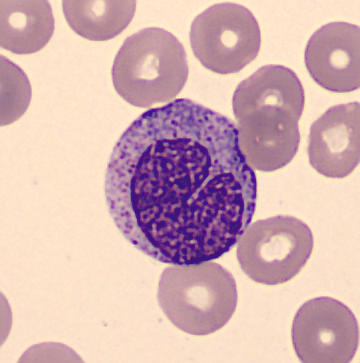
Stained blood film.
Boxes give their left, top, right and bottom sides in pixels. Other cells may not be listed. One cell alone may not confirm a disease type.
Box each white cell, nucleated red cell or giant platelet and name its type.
Metamyelocyte: left=100, top=97, right=257, bottom=268